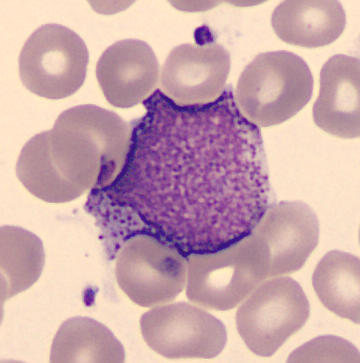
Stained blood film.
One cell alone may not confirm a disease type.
This is a myelocyte.